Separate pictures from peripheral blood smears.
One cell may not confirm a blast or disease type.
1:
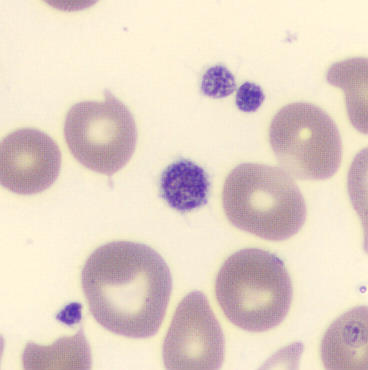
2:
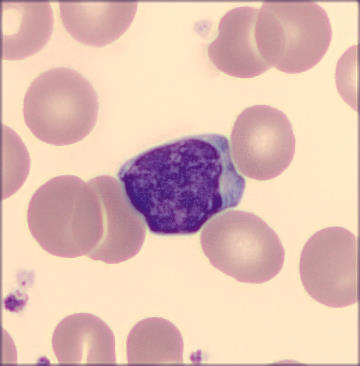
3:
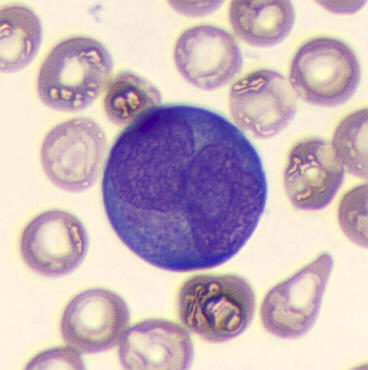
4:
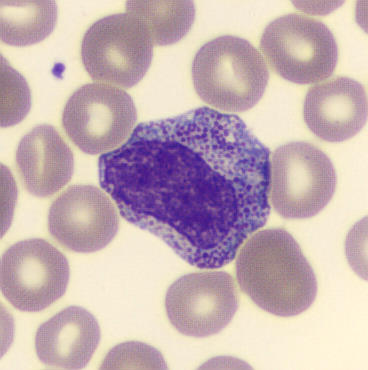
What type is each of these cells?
1: giant platelet
2: chronic lymphocytic leukemia cell
3: acute promyelocytic leukemia (AML-M3) cell
4: myelocyte